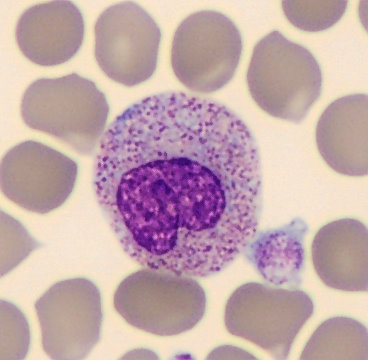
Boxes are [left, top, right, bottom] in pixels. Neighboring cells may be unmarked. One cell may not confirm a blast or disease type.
Microscope photo of a blood film.
Neutrophil: [90, 85, 265, 283]